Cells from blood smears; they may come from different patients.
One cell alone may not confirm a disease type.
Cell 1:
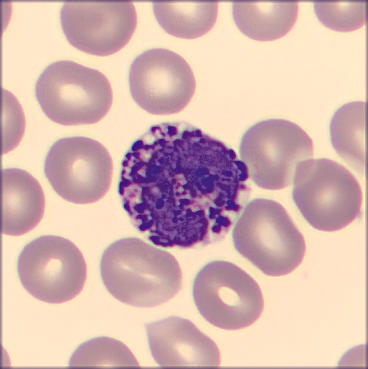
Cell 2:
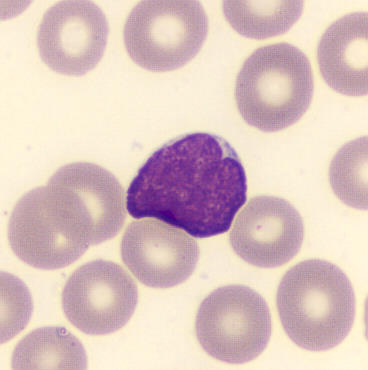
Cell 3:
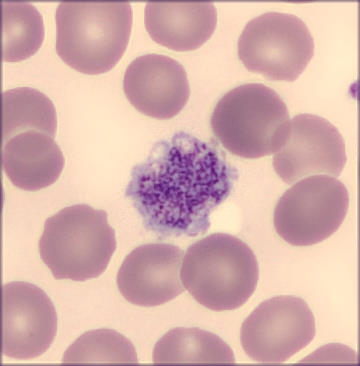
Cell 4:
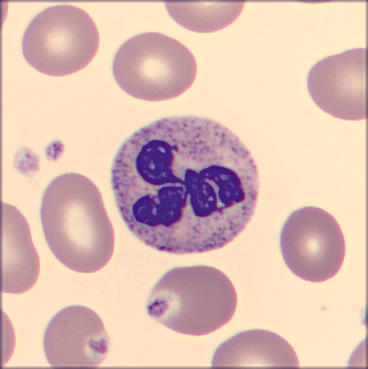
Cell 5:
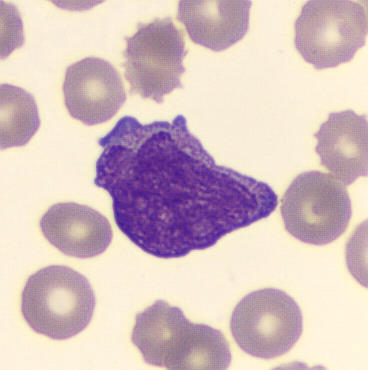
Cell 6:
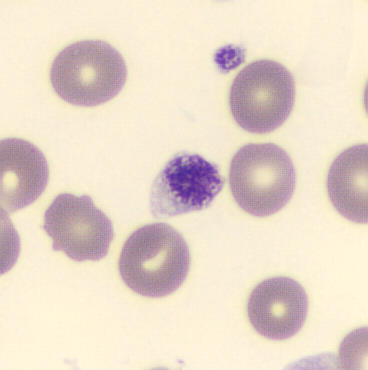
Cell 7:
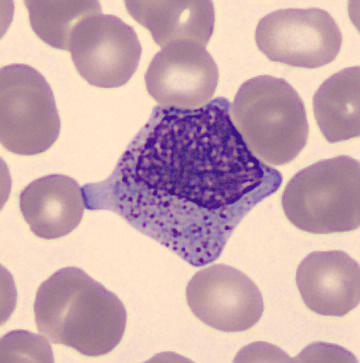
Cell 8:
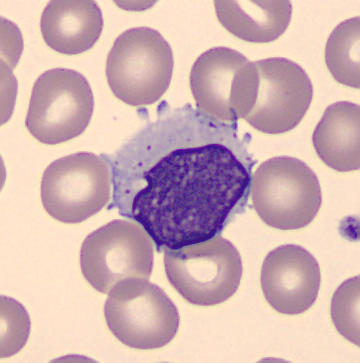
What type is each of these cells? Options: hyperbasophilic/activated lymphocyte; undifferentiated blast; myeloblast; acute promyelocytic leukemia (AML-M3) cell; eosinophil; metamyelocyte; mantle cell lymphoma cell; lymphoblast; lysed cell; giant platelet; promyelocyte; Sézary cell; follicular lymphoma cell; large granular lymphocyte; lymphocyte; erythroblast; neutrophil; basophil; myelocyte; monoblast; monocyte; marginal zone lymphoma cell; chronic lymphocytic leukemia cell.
Cell 1: basophil
Cell 2: mantle cell lymphoma cell
Cell 3: giant platelet
Cell 4: neutrophil
Cell 5: acute promyelocytic leukemia (AML-M3) cell
Cell 6: giant platelet
Cell 7: myelocyte
Cell 8: large granular lymphocyte